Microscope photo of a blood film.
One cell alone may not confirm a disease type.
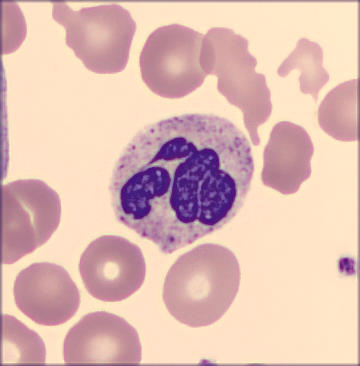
The cell is a neutrophil.